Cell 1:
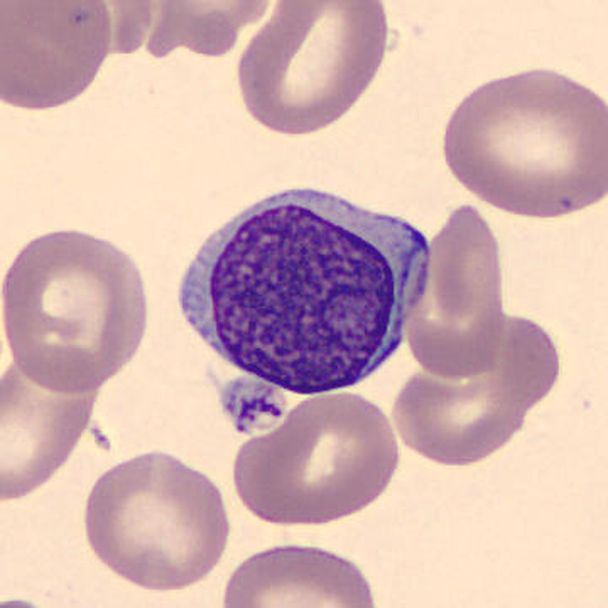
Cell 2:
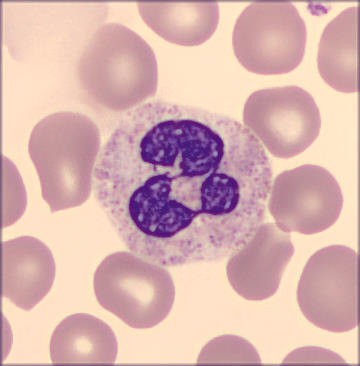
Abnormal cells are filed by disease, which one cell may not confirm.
Stained blood films; one typed cell per picture, not always from one patient.
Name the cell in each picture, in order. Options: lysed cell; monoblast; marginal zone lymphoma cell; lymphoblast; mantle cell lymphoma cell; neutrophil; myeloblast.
Cell 1: myeloblast
Cell 2: neutrophil